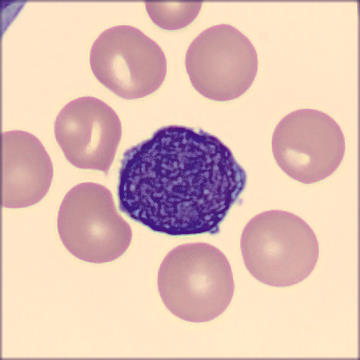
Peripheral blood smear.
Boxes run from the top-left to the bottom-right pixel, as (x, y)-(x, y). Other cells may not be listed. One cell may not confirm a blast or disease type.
Undifferentiated blast: (117, 121)-(248, 237)